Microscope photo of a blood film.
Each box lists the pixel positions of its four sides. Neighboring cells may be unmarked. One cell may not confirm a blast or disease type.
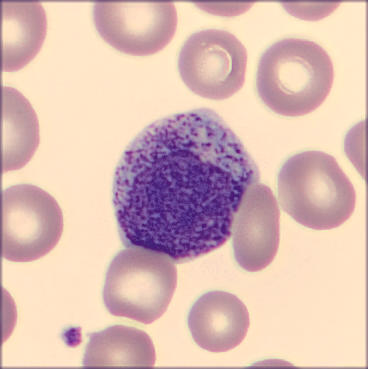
Myelocyte: left=107, top=108, right=256, bottom=262